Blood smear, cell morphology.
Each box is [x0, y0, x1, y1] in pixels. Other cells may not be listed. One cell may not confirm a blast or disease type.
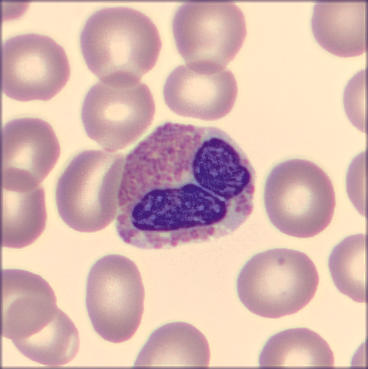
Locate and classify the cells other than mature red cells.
Eosinophil: [112, 121, 256, 249]